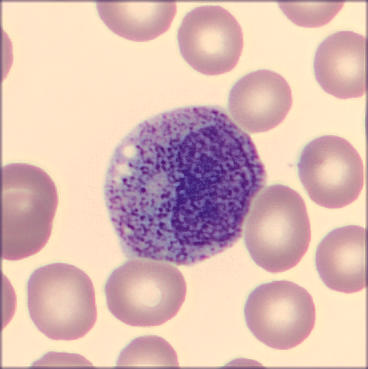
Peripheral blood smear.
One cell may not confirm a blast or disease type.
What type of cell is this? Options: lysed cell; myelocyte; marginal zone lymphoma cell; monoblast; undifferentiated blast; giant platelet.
Myelocyte.